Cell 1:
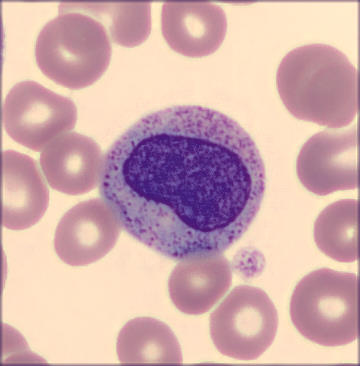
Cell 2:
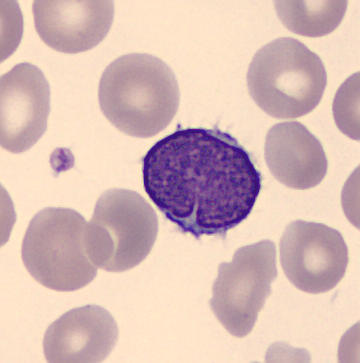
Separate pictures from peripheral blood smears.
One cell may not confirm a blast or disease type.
Cell 1: metamyelocyte
Cell 2: mantle cell lymphoma cell